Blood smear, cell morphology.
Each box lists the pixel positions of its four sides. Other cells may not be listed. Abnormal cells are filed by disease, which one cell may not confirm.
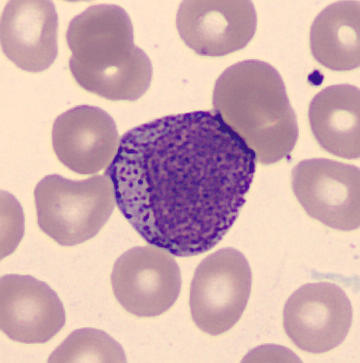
Myelocyte: left=105, top=109, right=256, bottom=258